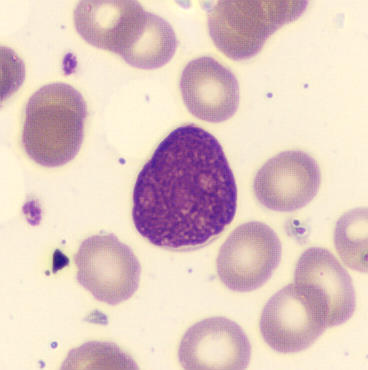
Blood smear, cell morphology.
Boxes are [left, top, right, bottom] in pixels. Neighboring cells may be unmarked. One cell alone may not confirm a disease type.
[128, 122, 241, 253]: lymphoblast